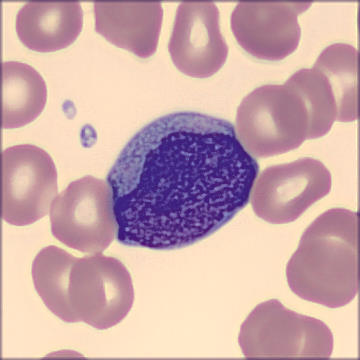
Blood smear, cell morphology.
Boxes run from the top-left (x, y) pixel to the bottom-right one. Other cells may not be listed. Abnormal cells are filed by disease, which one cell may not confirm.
Myeloblast: (105, 109) to (259, 252)